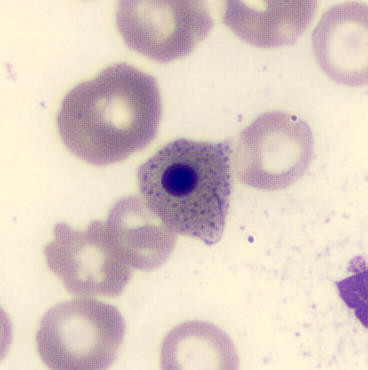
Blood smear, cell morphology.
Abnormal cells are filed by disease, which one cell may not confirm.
Classified as an erythroblast.